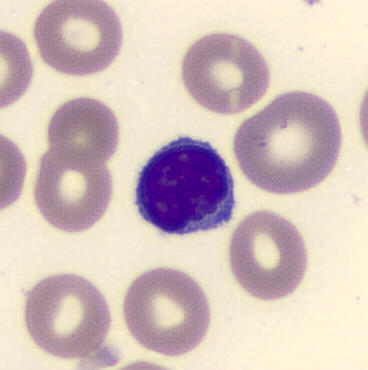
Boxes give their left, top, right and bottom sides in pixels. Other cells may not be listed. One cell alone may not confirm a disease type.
Microscope photo of a blood film.
Lymphocyte: left=133, top=133, right=237, bottom=237